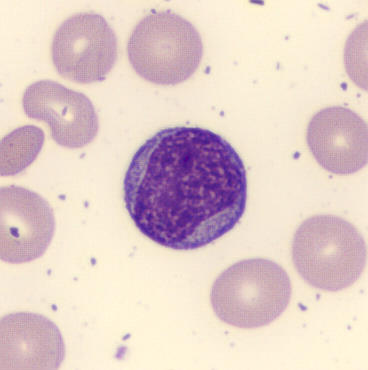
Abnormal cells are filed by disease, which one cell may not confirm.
Peripheral blood smear.
This is a lymphoblast.